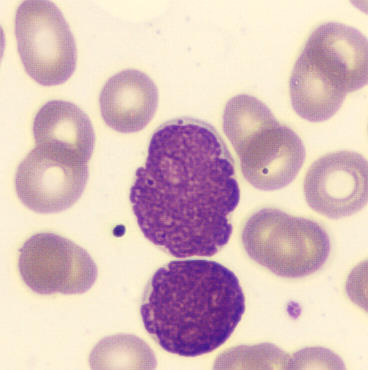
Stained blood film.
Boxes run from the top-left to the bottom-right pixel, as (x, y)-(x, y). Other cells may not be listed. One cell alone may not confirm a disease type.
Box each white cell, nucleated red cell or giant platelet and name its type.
Lymphoblast: (122, 258)-(236, 337)
Lymphoblast: (127, 116)-(242, 261)